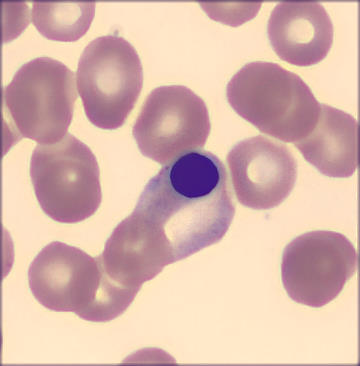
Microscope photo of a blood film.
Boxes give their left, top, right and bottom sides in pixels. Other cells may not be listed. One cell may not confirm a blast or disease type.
Erythroblast: left=133, top=150, right=234, bottom=263